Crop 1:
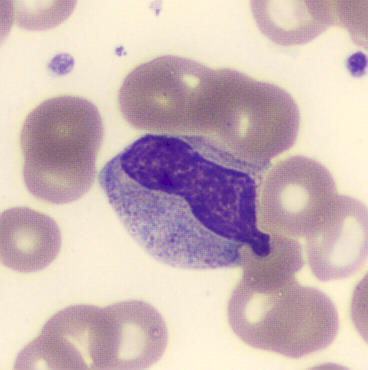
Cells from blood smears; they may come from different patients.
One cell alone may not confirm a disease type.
Metamyelocyte.
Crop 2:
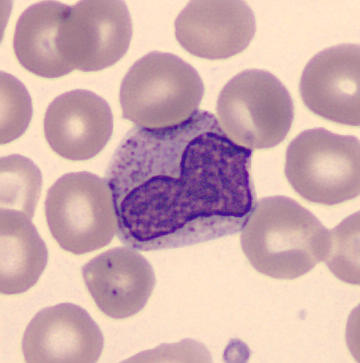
Metamyelocyte.